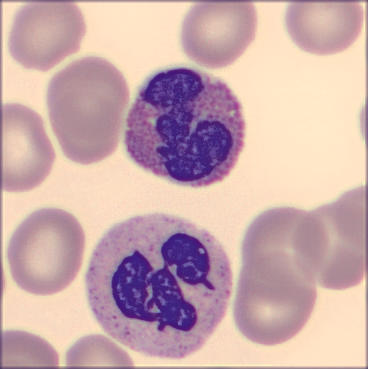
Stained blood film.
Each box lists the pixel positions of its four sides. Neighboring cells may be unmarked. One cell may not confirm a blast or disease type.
Neutrophil: left=83, top=210, right=232, bottom=362
Eosinophil: left=124, top=64, right=245, bottom=188